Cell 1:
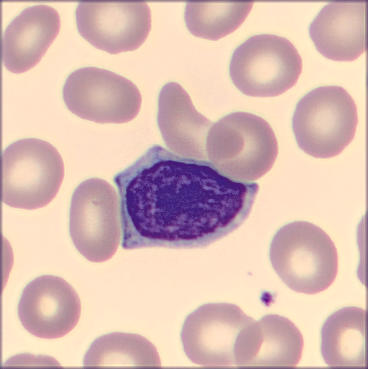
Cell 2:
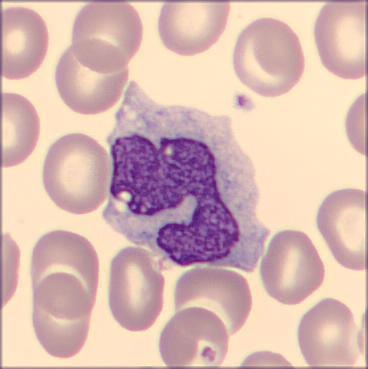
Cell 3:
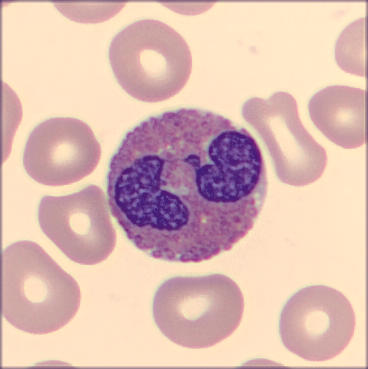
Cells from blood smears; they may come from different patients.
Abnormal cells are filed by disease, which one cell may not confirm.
Cell 1: chronic lymphocytic leukemia cell
Cell 2: monocyte
Cell 3: eosinophil